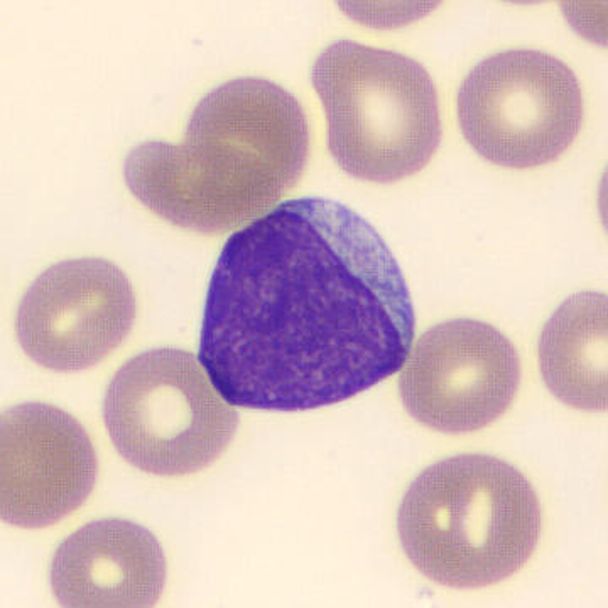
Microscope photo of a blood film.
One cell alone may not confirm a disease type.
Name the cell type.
The cell is an undifferentiated blast.